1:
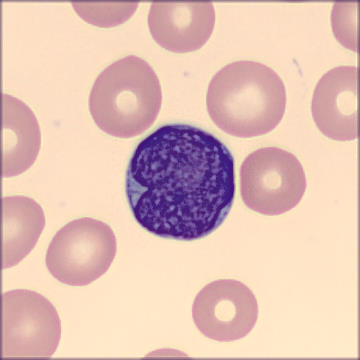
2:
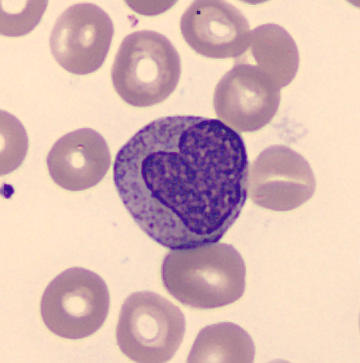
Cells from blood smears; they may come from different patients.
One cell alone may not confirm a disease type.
1: undifferentiated blast
2: metamyelocyte